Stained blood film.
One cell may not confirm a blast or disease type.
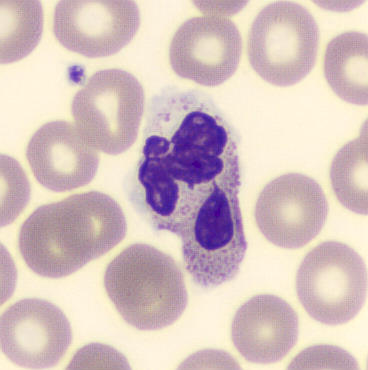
This is a neutrophil.